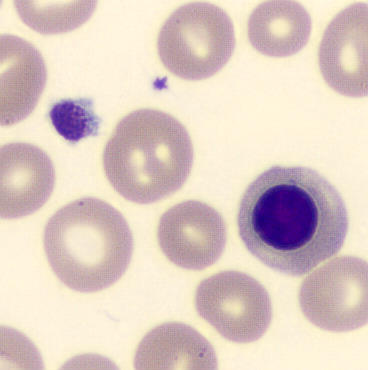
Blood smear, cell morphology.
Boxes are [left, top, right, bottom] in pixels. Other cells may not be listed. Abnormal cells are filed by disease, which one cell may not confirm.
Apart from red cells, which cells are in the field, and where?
Erythroblast: [237, 162, 349, 276]